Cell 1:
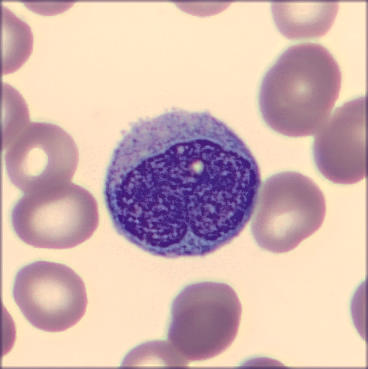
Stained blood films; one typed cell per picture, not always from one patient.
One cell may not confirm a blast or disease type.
Monocyte.
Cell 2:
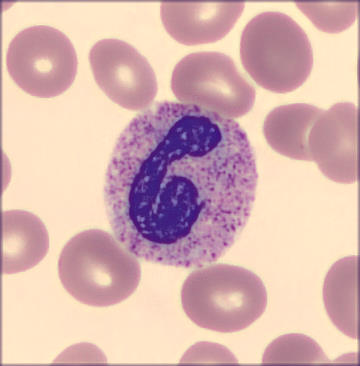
Neutrophil.